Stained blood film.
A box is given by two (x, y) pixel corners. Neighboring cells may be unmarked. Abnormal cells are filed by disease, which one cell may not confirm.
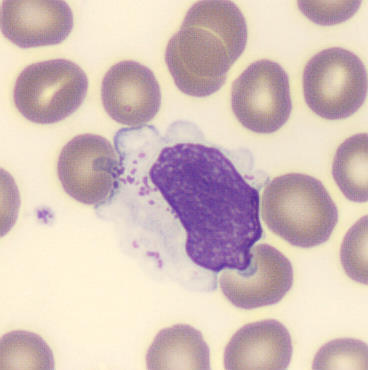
Large granular lymphocyte: (142, 137)-(261, 292)